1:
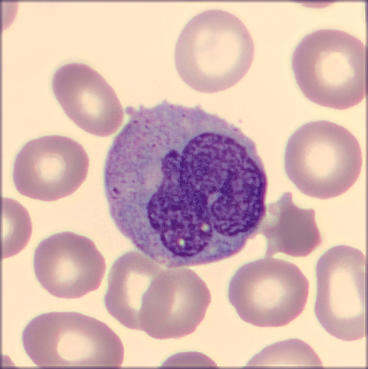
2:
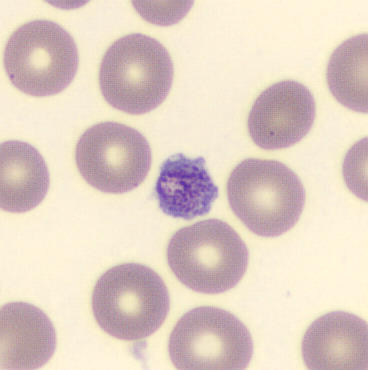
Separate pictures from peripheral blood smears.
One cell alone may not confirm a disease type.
1: monocyte
2: giant platelet